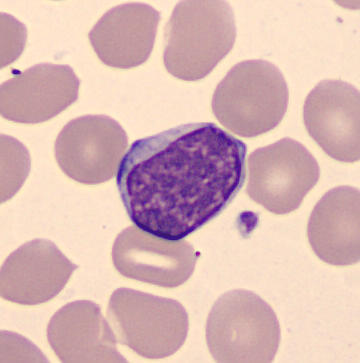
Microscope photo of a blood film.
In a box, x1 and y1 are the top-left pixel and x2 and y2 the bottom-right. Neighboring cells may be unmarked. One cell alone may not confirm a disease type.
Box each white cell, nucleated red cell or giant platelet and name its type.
Lymphocyte: x1=117 y1=119 x2=245 y2=242